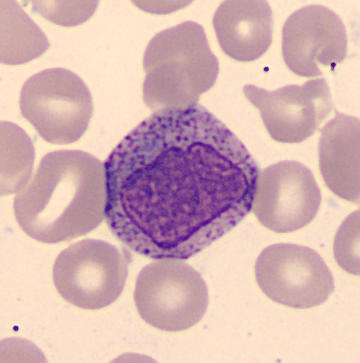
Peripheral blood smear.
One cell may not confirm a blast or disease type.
The cell is a myelocyte.